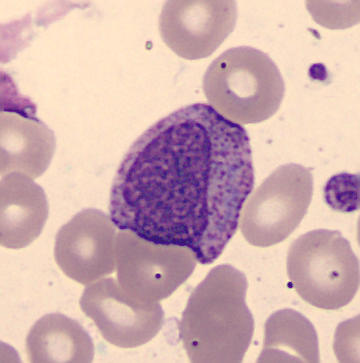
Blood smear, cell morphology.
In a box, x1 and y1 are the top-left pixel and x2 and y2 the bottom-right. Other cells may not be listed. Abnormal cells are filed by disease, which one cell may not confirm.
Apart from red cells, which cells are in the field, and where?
Myelocyte: x1=107 y1=103 x2=254 y2=265